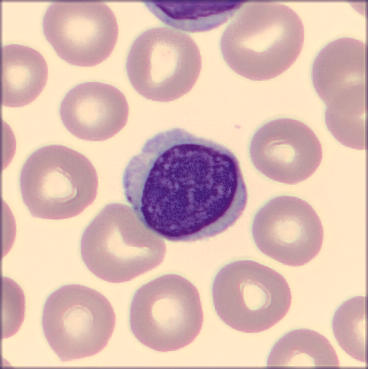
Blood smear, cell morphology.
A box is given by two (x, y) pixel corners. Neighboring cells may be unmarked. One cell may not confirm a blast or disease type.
Chronic lymphocytic leukemia cell: (122, 126)-(248, 242)